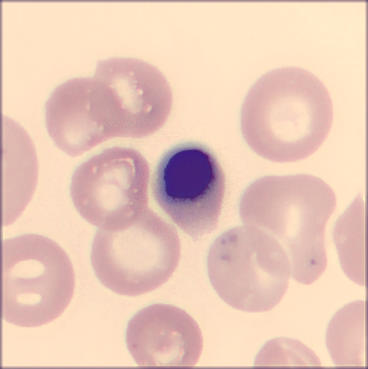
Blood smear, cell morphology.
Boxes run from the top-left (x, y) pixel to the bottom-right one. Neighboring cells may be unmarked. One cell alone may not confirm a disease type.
(151, 142) to (226, 232): erythroblast